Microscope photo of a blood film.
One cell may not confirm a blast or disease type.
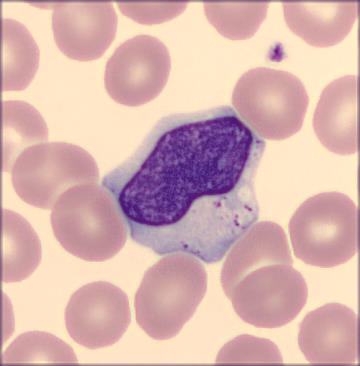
Cell type: large granular lymphocyte.